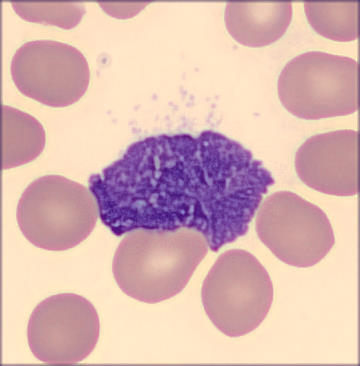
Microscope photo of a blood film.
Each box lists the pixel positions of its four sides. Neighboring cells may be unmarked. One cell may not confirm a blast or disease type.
Lysed cell: left=86, top=125, right=271, bottom=254